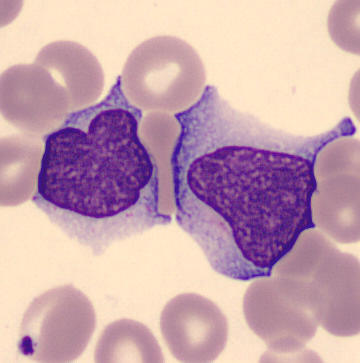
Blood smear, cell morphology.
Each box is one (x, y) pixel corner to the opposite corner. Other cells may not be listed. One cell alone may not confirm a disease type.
Hyperbasophilic/activated lymphocyte: (30, 84) to (167, 251)
Hyperbasophilic/activated lymphocyte: (158, 89) to (317, 281)